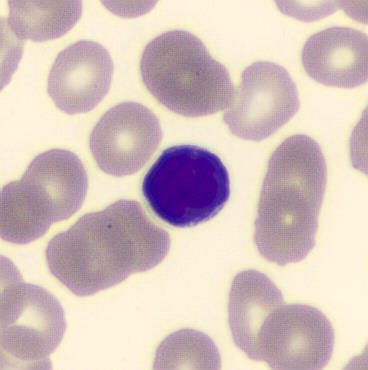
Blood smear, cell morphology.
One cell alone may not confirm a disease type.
Chronic lymphocytic leukemia cell.